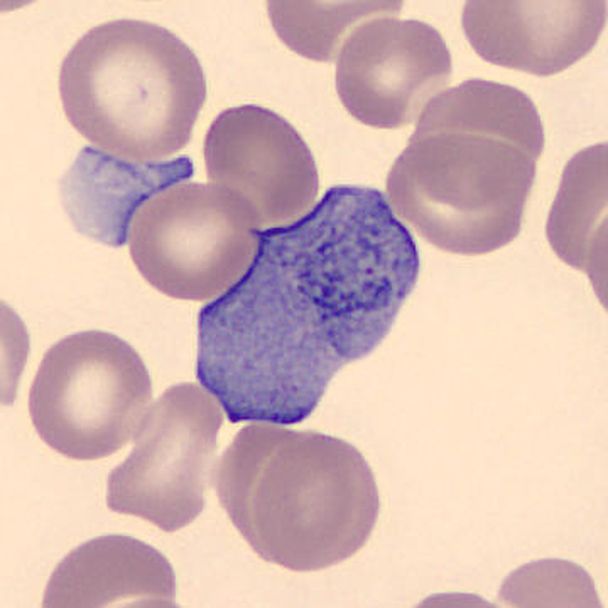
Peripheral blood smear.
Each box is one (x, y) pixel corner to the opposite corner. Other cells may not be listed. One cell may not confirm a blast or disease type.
(192, 180) to (426, 431): giant platelet